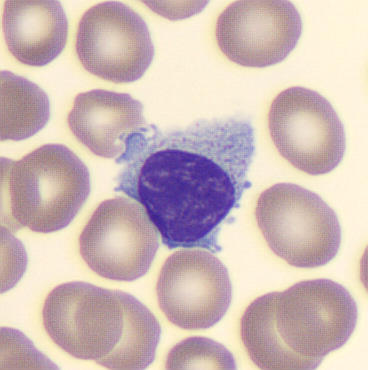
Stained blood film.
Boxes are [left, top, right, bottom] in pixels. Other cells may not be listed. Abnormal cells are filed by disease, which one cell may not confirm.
[113, 114, 258, 254]: large granular lymphocyte